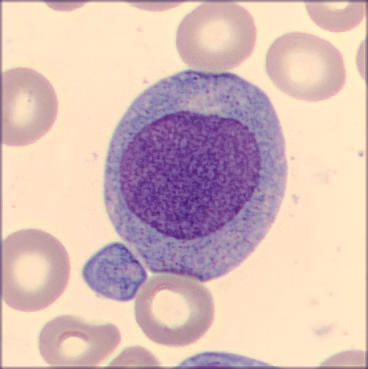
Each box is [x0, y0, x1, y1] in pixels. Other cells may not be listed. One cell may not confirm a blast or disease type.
Microscope photo of a blood film.
Monoblast: [101, 65, 288, 283]